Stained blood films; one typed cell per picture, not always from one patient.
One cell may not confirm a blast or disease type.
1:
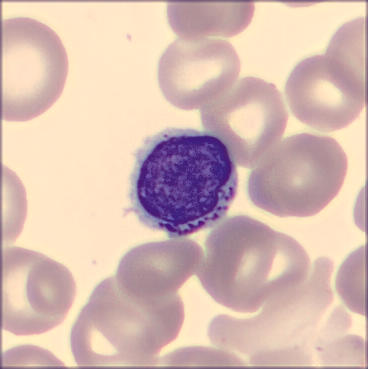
Large granular lymphocyte.
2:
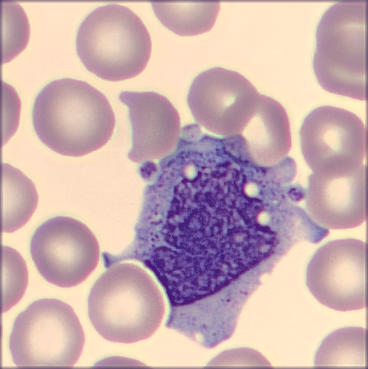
Monocyte.
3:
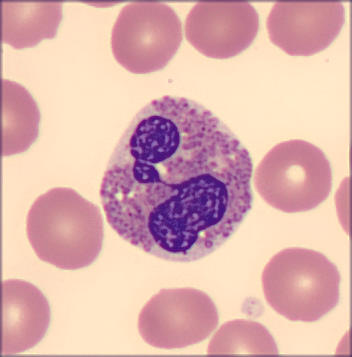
Eosinophil.